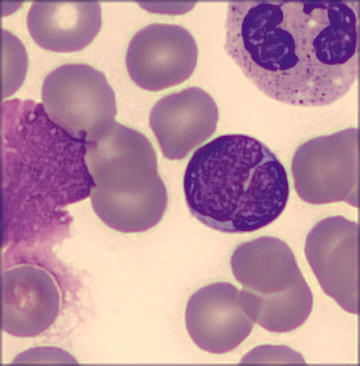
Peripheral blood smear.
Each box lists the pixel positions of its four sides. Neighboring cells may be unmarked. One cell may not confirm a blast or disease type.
3 cells are marked: lysed cell (1), follicular lymphoma cell (1) and neutrophil (1).
left=0, top=43, right=114, bottom=296: lysed cell
left=181, top=132, right=290, bottom=236: follicular lymphoma cell
left=224, top=0, right=333, bottom=110: neutrophil